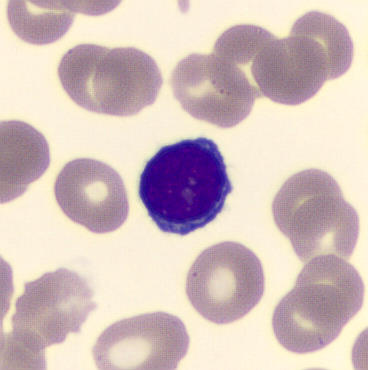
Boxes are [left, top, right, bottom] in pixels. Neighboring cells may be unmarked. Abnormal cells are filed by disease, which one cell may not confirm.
Blood smear, cell morphology.
Lymphocyte: [136, 134, 233, 237]